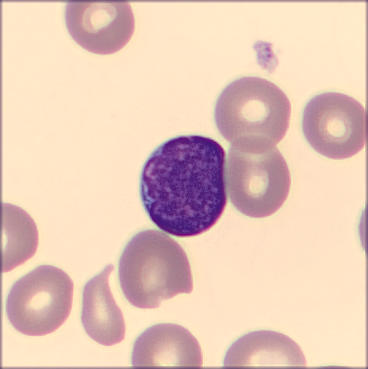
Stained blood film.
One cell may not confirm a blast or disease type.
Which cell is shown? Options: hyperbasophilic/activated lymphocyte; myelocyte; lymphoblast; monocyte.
Lymphoblast.